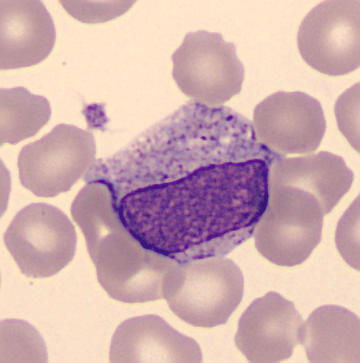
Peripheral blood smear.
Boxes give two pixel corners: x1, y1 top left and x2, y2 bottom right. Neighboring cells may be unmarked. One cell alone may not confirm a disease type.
Myelocyte: x1=90 y1=99 x2=273 y2=272